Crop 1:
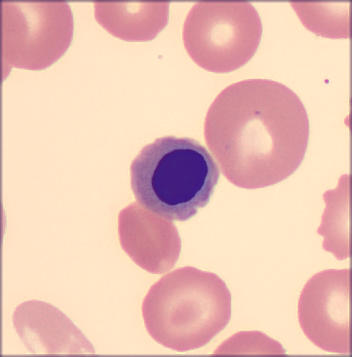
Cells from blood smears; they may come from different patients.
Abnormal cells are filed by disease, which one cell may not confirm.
Erythroblast.
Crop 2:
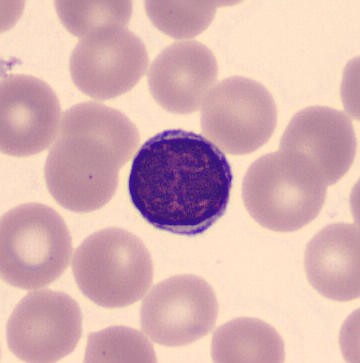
Chronic lymphocytic leukemia cell.
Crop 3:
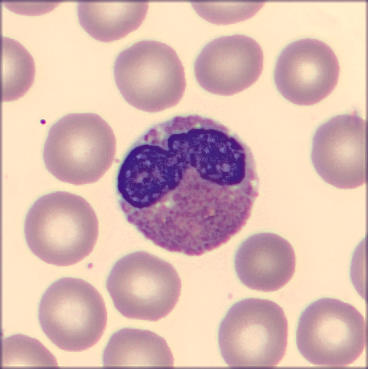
Eosinophil.
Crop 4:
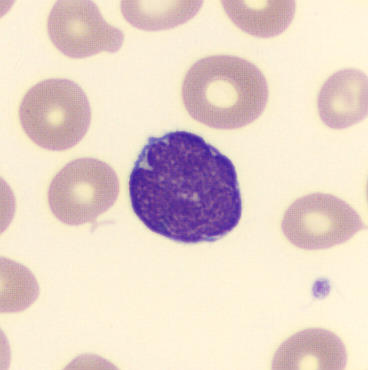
Mantle cell lymphoma cell.